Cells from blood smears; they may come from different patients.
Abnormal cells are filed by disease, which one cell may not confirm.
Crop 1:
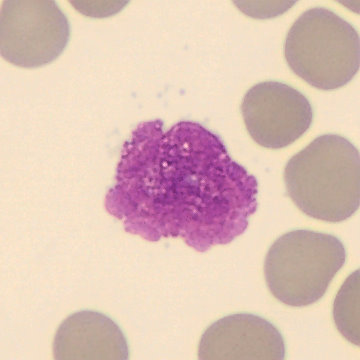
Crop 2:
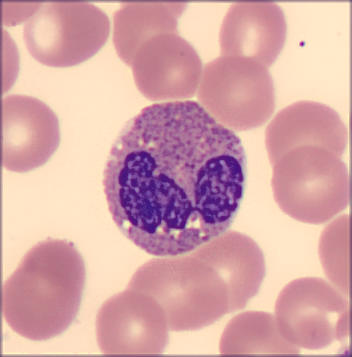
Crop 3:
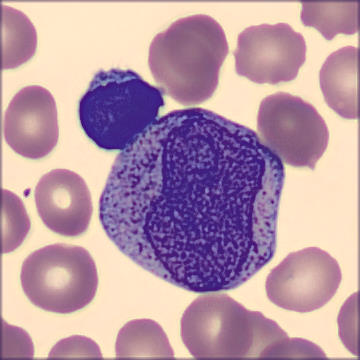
Crop 1: lysed cell
Crop 2: eosinophil
Crop 3: acute promyelocytic leukemia (AML-M3) cell